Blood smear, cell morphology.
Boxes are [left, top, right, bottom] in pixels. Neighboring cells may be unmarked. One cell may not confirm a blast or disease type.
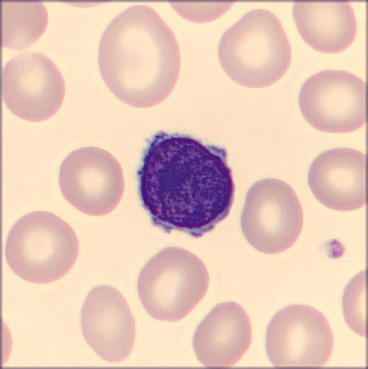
Sézary cell: [135, 128, 234, 238]